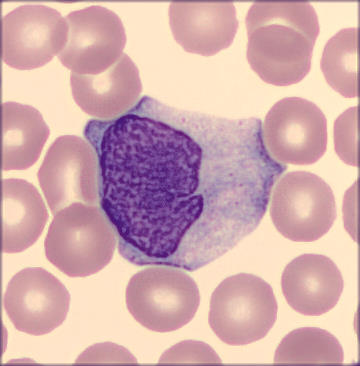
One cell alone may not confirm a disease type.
Stained blood film.
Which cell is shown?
Monocyte.